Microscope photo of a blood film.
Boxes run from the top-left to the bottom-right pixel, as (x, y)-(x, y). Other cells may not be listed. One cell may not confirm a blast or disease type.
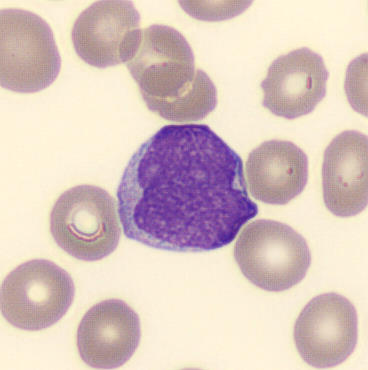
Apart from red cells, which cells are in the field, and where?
Myeloblast: (110, 120)-(260, 258)